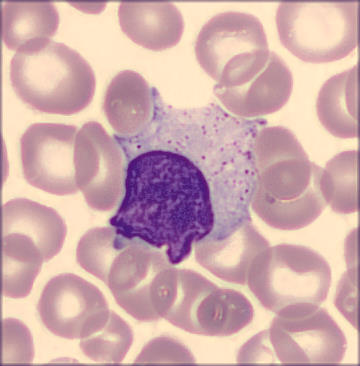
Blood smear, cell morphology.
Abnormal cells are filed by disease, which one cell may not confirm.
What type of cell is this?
Large granular lymphocyte.